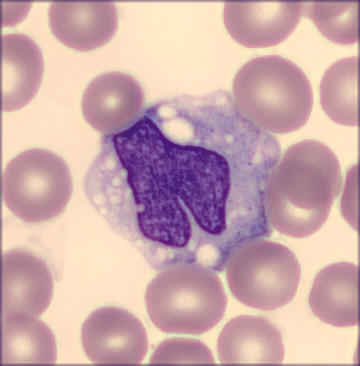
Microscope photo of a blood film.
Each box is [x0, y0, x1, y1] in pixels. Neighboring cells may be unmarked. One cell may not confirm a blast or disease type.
Monocyte: [84, 87, 284, 278]